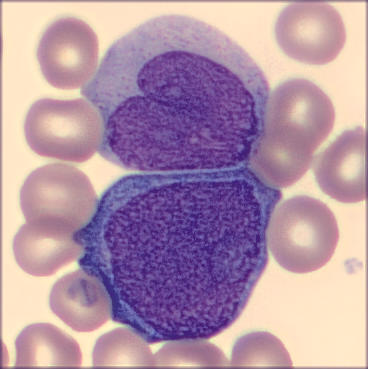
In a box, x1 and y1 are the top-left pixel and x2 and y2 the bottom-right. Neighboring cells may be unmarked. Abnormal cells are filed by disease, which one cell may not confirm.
Blood smear, cell morphology.
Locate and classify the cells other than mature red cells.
Monoblast: x1=71 y1=166 x2=279 y2=343
Monoblast: x1=84 y1=15 x2=270 y2=180